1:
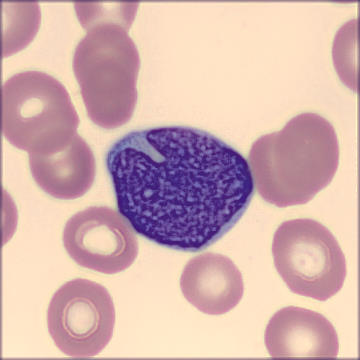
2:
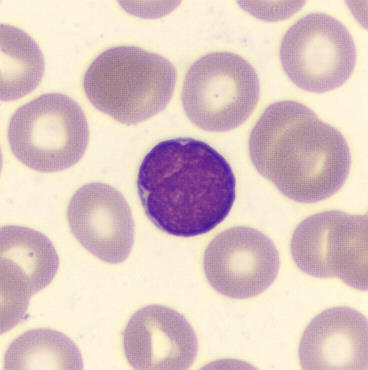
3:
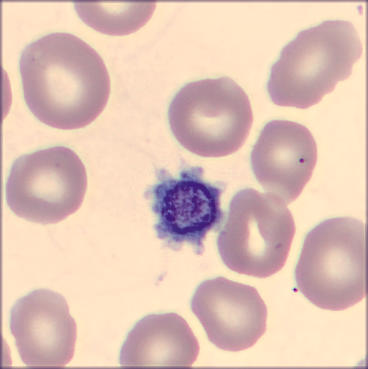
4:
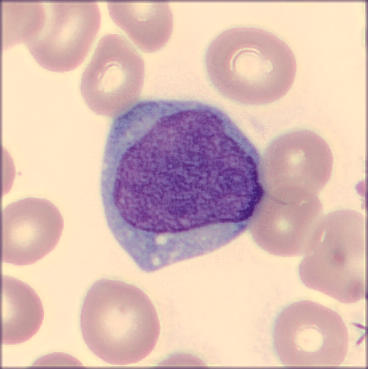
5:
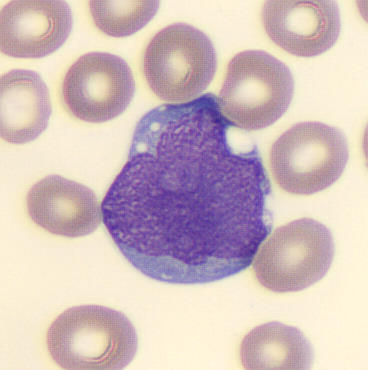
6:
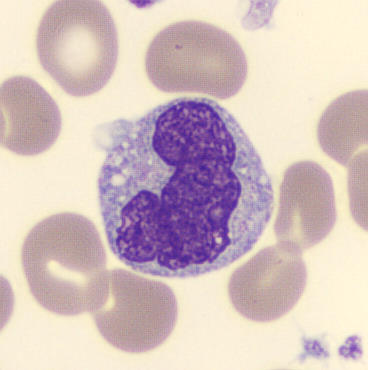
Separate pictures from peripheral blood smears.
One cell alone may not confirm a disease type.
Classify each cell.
1: undifferentiated blast
2: mantle cell lymphoma cell
3: giant platelet
4: monoblast
5: myeloblast
6: monocyte